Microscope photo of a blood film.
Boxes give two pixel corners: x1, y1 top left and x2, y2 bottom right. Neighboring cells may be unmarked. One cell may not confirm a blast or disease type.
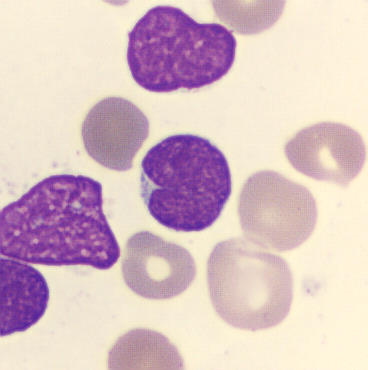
Lysed cell: x1=0 y1=184 x2=142 y2=256
Follicular lymphoma cell: x1=122 y1=3 x2=240 y2=95
Follicular lymphoma cell: x1=139 y1=131 x2=234 y2=231
3 cells are marked: follicular lymphoma cell (2) and lysed cell (1).